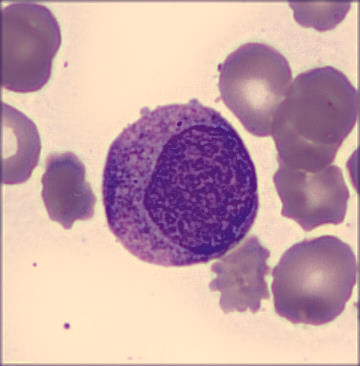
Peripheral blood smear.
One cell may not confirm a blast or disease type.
The cell is an acute promyelocytic leukemia (AML-M3) cell.